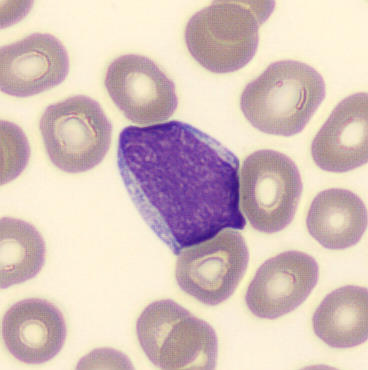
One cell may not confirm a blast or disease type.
Blood smear, cell morphology.
Myeloblast.